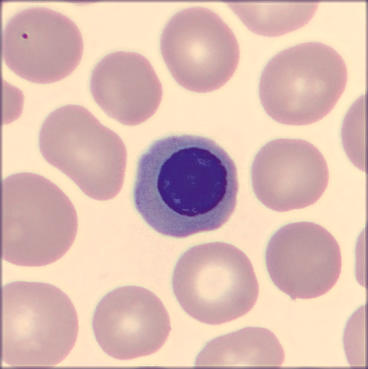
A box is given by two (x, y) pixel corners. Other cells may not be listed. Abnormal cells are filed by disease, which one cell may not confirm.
Stained blood film.
Erythroblast: (131, 133)-(239, 239)